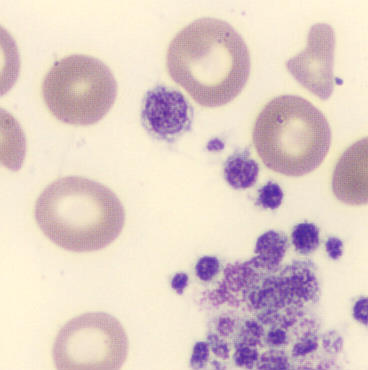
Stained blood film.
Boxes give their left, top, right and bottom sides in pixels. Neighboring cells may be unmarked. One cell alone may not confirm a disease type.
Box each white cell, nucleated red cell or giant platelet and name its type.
Giant platelet: left=111, top=58, right=282, bottom=199